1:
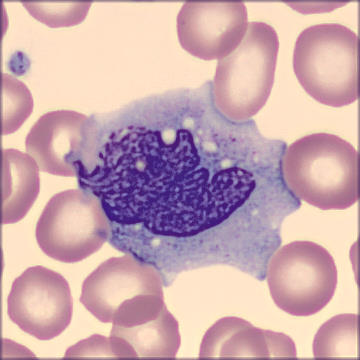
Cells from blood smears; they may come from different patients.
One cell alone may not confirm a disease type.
Monocyte.
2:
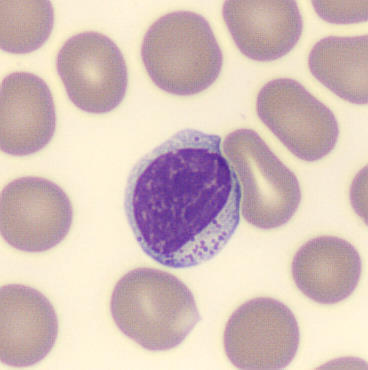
Large granular lymphocyte.